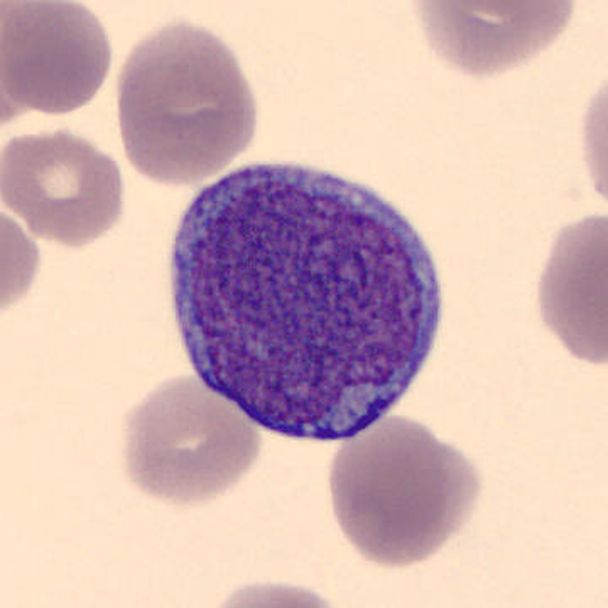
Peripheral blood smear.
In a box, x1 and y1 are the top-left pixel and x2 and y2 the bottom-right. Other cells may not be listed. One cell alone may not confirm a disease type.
x1=167 y1=159 x2=446 y2=442: myeloblast